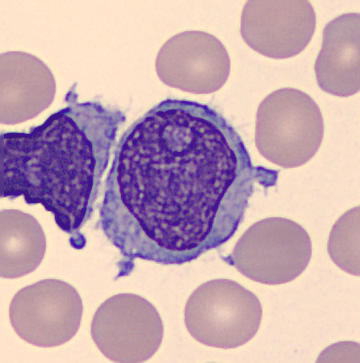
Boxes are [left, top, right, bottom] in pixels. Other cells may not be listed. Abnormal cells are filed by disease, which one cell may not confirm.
Peripheral blood smear.
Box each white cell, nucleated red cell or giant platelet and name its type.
Lymphocyte: [0, 94, 122, 234]
Mantle cell lymphoma cell: [96, 97, 255, 267]